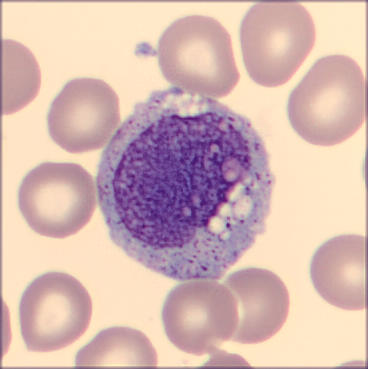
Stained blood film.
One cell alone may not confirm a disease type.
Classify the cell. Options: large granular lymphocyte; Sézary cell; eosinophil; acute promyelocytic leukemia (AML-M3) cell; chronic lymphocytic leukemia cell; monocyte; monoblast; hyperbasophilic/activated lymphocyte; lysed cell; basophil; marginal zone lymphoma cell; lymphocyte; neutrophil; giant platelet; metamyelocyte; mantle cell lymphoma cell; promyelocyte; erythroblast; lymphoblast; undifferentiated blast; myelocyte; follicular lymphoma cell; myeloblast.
This is a monocyte.